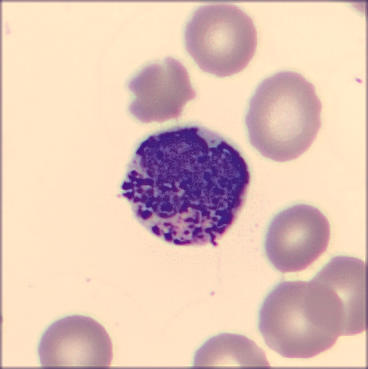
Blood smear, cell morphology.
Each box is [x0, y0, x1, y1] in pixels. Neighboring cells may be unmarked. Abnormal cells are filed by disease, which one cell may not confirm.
Basophil: [119, 123, 251, 249]